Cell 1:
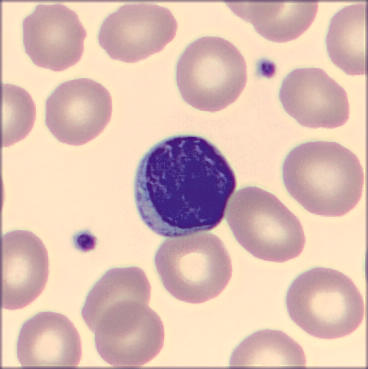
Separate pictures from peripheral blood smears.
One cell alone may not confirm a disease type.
Chronic lymphocytic leukemia cell.
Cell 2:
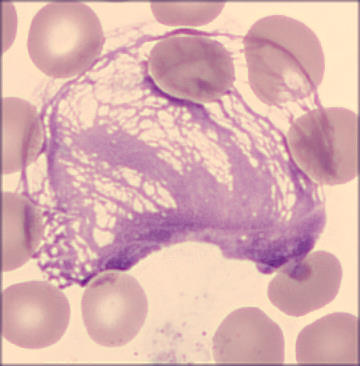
Lysed cell.
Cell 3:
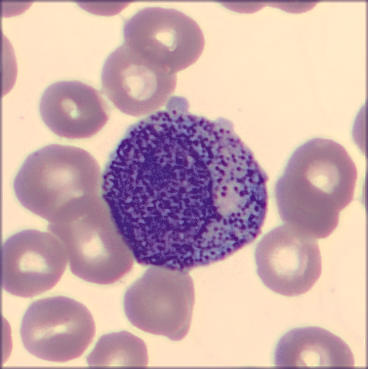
Promyelocyte.